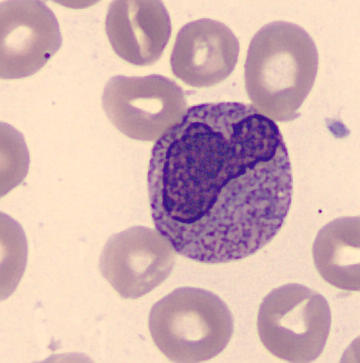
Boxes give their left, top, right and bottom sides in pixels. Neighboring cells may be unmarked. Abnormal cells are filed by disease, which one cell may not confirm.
Stained blood film.
Metamyelocyte: left=146, top=98, right=294, bottom=265